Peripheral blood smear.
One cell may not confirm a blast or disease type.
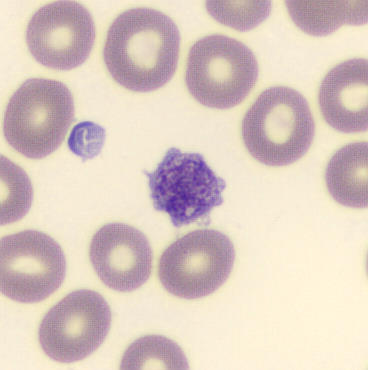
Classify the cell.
The cell is a giant platelet.